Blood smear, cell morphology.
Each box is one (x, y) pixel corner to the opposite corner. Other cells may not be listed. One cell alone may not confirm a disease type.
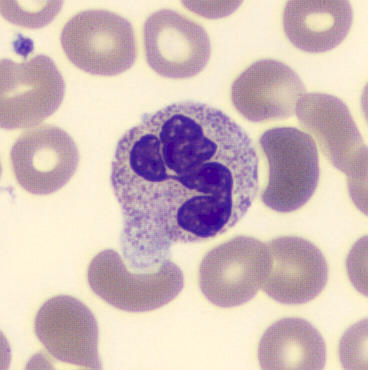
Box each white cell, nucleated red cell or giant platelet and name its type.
Neutrophil: (108, 96) to (259, 260)